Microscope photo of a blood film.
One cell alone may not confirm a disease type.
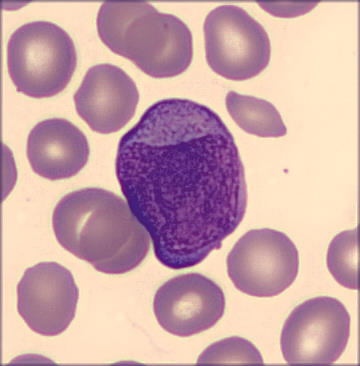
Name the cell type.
This is an acute promyelocytic leukemia (AML-M3) cell.